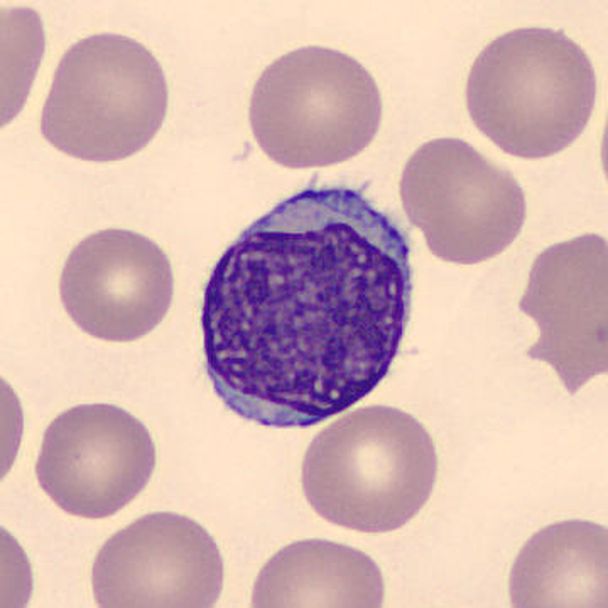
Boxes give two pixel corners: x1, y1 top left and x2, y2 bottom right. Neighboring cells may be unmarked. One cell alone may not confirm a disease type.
Stained blood film.
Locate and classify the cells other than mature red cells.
Marginal zone lymphoma cell: x1=198 y1=182 x2=420 y2=432